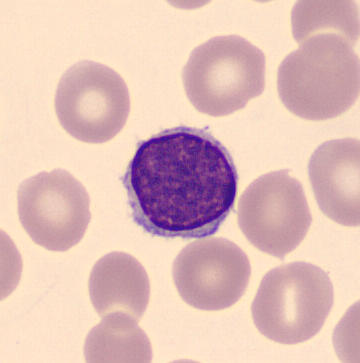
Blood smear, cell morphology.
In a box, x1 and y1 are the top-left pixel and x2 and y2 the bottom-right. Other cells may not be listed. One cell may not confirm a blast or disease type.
Marginal zone lymphoma cell: x1=122 y1=124 x2=238 y2=240